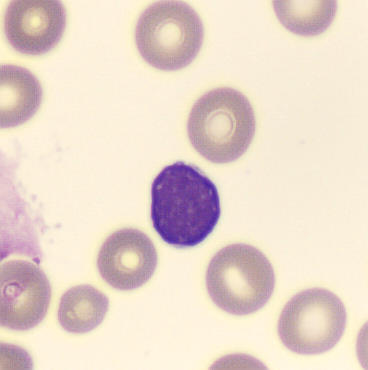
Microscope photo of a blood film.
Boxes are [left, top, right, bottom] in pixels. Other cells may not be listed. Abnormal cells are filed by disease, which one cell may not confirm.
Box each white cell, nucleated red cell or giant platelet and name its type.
Follicular lymphoma cell: [147, 159, 224, 249]